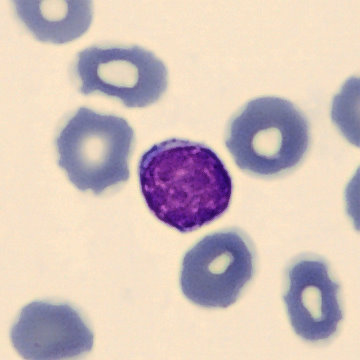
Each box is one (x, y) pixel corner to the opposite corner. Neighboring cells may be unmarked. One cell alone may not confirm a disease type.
Stained blood film.
Chronic lymphocytic leukemia cell: (137, 135) to (232, 234)